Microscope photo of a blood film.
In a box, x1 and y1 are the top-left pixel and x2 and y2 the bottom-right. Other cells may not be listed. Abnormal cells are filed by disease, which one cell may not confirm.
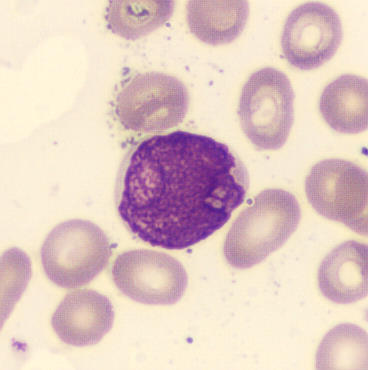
Lymphoblast: x1=111 y1=128 x2=249 y2=252